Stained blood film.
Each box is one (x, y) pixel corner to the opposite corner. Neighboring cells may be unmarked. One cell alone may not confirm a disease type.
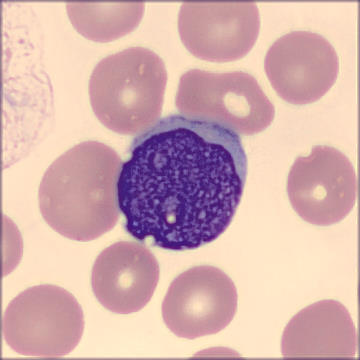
Undifferentiated blast: (114, 114) to (250, 253)